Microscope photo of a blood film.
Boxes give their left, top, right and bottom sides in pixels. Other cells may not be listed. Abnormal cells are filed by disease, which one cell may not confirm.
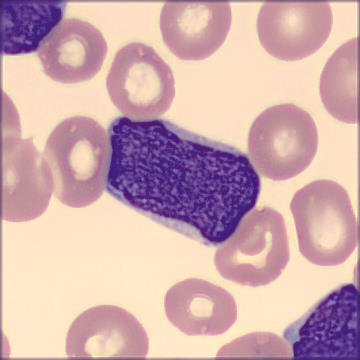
Undifferentiated blast: left=101, top=114, right=261, bottom=247